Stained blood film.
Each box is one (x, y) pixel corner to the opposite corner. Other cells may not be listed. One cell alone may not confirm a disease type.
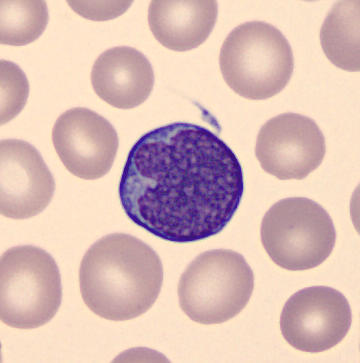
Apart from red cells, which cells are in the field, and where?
Lymphocyte: (117, 119) to (246, 245)